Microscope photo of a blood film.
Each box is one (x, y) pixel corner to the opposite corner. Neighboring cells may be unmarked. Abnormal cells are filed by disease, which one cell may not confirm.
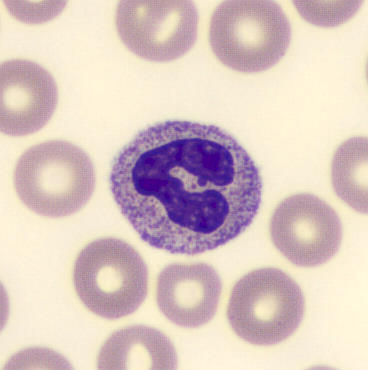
Neutrophil: (107, 115) to (265, 260)